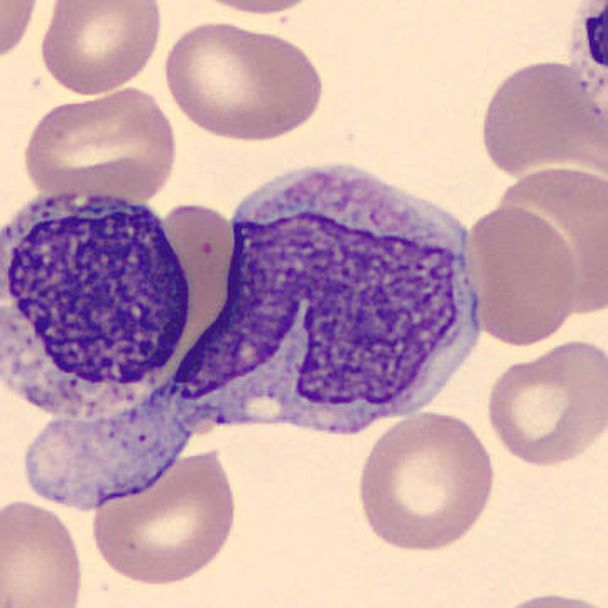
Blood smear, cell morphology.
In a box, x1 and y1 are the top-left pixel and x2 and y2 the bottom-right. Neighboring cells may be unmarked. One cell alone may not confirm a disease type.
Monocyte: x1=170 y1=164 x2=476 y2=431